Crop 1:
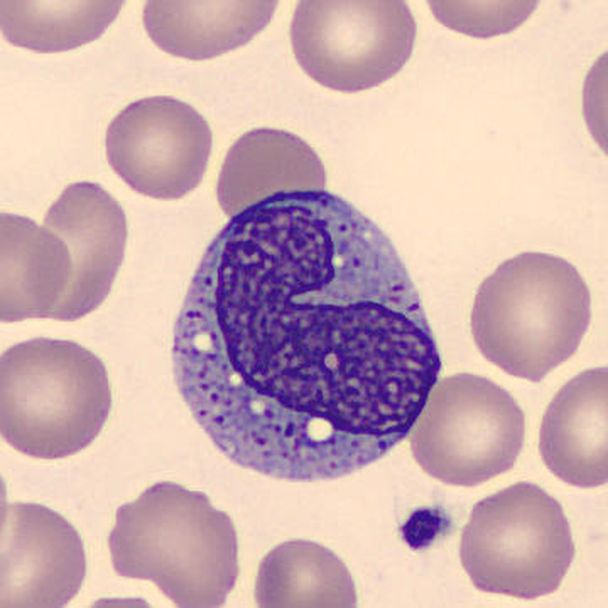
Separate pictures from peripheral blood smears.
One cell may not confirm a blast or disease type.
Monocyte.
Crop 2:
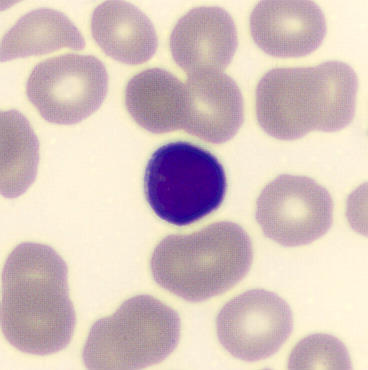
Chronic lymphocytic leukemia cell.
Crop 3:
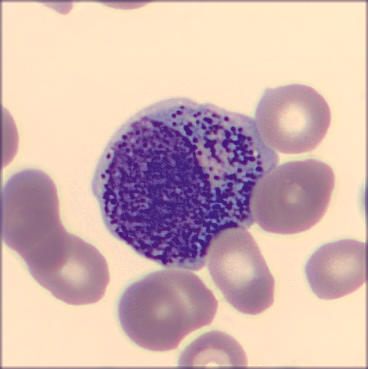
Promyelocyte.
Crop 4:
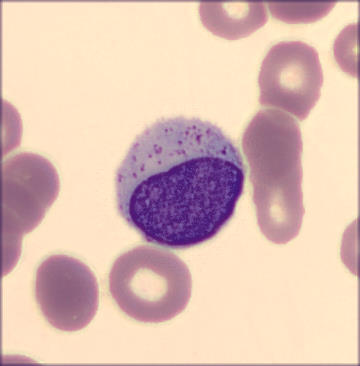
Large granular lymphocyte.